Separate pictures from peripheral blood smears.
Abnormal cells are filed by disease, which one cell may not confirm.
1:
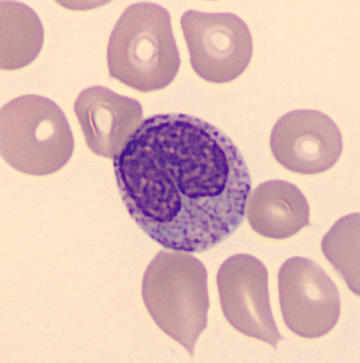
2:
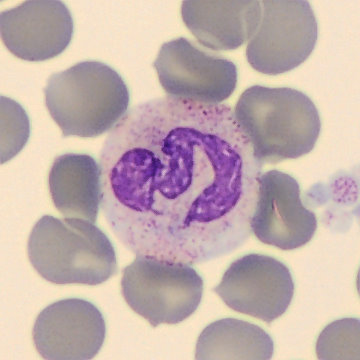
1: metamyelocyte
2: neutrophil